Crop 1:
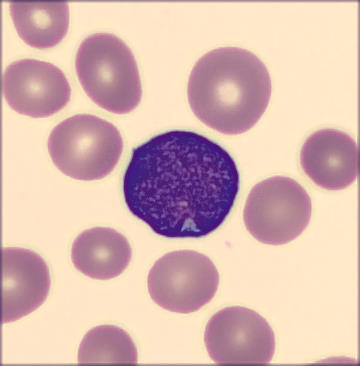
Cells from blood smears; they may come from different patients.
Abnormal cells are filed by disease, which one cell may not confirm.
Follicular lymphoma cell.
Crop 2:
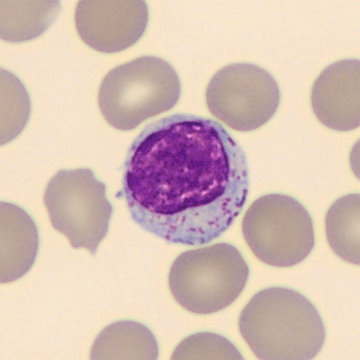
Chronic lymphocytic leukemia cell.
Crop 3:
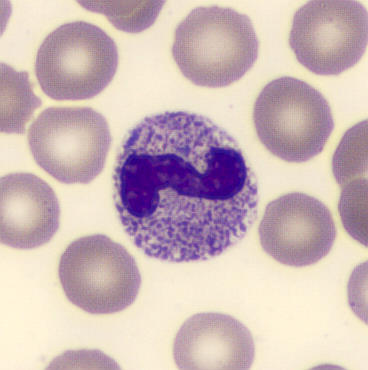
Neutrophil.
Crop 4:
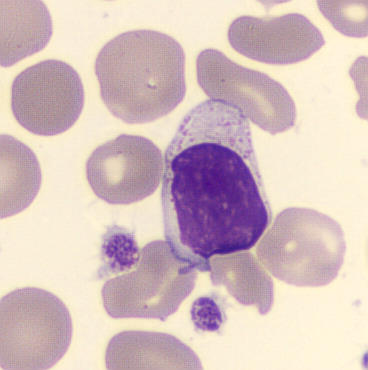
Large granular lymphocyte.